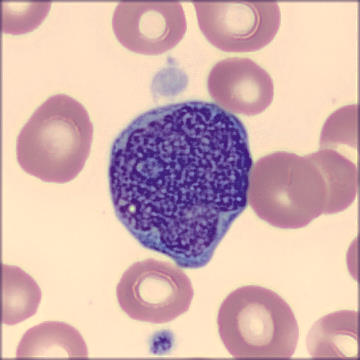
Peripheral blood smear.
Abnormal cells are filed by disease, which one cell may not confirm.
Undifferentiated blast.